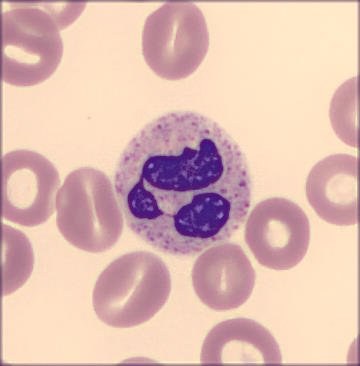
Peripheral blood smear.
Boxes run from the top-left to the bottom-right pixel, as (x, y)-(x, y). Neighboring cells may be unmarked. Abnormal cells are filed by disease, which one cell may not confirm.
Neutrophil: (113, 109)-(252, 259)